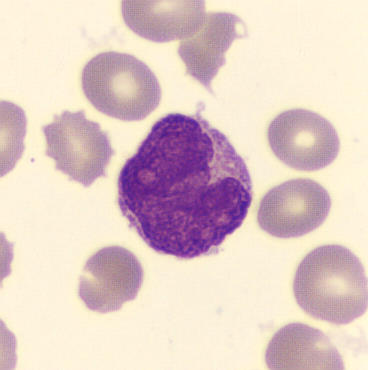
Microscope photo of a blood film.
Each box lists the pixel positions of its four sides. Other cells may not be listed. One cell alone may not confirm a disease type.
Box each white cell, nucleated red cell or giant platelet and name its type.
Acute promyelocytic leukemia (AML-M3) cell: left=114, top=110, right=255, bottom=261